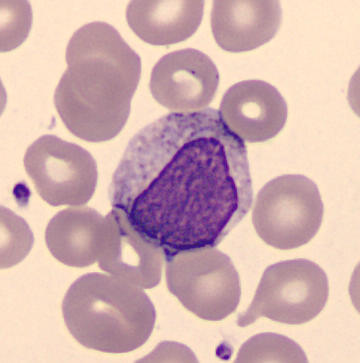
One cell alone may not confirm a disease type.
Microscope photo of a blood film.
This is a myelocyte.